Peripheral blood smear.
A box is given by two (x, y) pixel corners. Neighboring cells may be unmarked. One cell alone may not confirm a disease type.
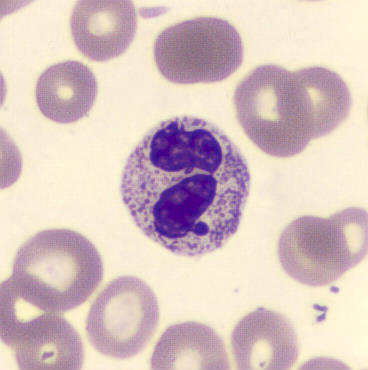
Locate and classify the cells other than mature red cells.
Neutrophil: (118, 114)-(254, 261)